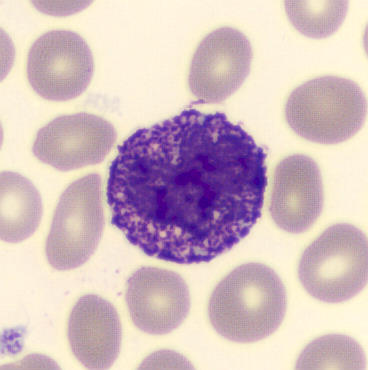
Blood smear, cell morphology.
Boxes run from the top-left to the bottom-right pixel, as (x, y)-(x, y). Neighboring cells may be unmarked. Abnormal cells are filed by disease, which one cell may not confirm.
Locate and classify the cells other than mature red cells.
Basophil: (103, 100)-(272, 268)